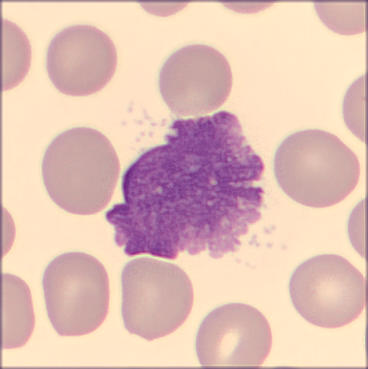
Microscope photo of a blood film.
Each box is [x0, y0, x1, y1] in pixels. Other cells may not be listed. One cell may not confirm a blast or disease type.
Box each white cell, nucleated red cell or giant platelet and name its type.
Lysed cell: [106, 112, 266, 261]